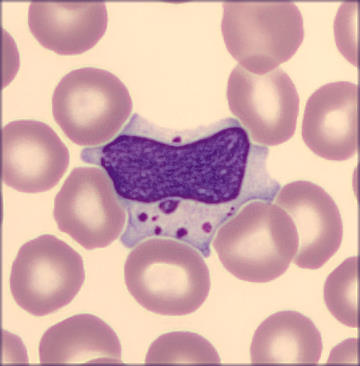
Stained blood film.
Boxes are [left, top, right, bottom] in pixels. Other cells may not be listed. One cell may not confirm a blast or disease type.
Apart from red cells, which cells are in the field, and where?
Large granular lymphocyte: [94, 114, 275, 261]